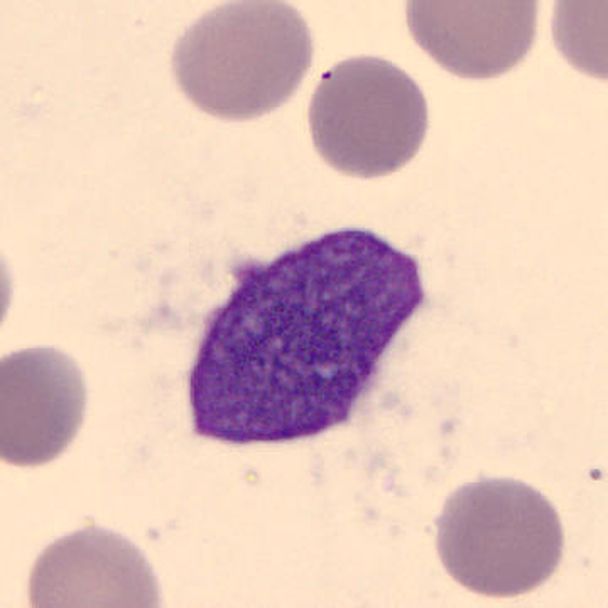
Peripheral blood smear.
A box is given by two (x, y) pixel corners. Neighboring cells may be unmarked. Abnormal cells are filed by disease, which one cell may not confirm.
(187, 226)-(426, 447): lysed cell